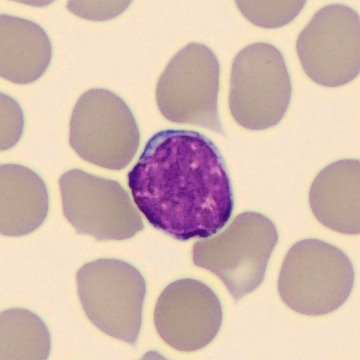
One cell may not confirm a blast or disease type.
Blood smear, cell morphology.
Cell type: chronic lymphocytic leukemia cell.